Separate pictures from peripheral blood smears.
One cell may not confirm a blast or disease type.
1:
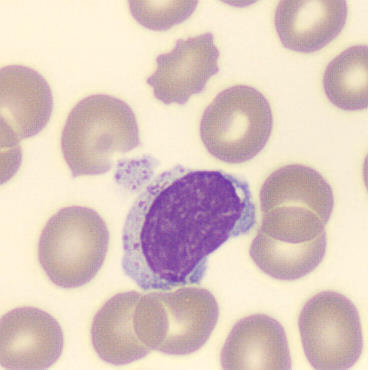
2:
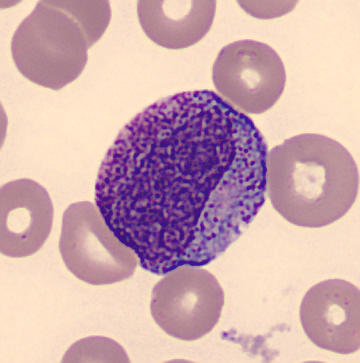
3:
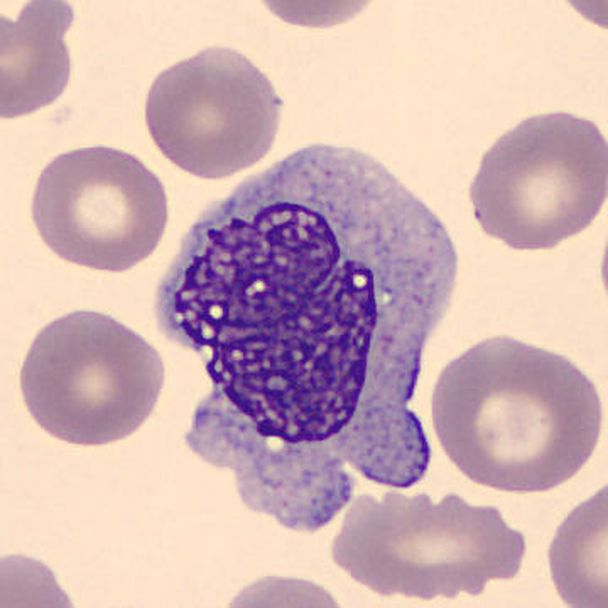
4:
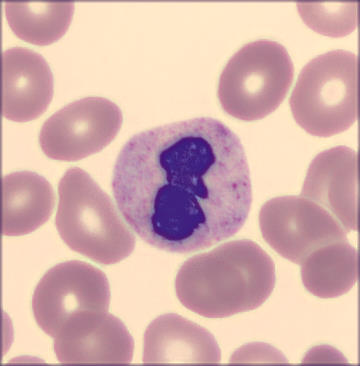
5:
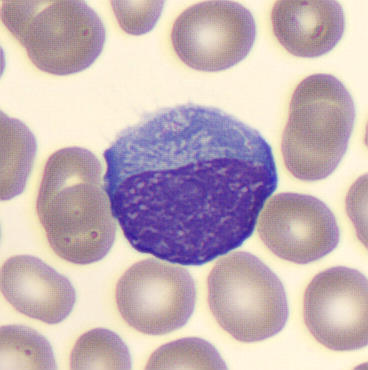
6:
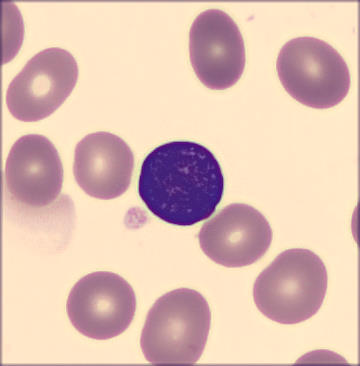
1: large granular lymphocyte
2: promyelocyte
3: monoblast
4: neutrophil
5: hyperbasophilic/activated lymphocyte
6: follicular lymphoma cell